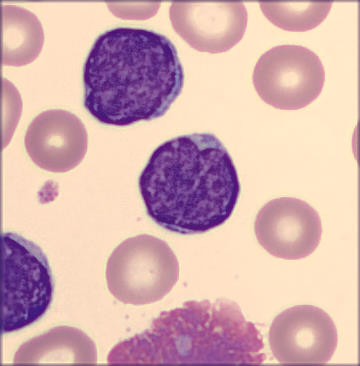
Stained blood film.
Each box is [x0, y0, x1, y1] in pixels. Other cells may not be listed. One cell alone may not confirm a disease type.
3 cells are marked: chronic lymphocytic leukemia cell (2) and lysed cell (1).
Chronic lymphocytic leukemia cell: [80, 25, 183, 127]
Lysed cell: [89, 287, 269, 358]
Chronic lymphocytic leukemia cell: [138, 131, 241, 236]